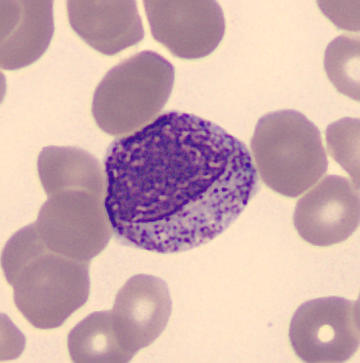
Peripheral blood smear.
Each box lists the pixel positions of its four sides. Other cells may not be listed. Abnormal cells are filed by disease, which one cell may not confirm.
left=100, top=108, right=256, bottom=256: myelocyte